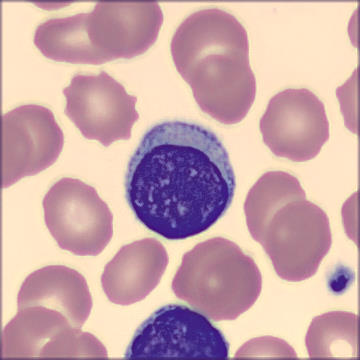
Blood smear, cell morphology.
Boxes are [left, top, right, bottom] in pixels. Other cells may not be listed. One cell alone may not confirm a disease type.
Chronic lymphocytic leukemia cell: [124, 119, 238, 240]